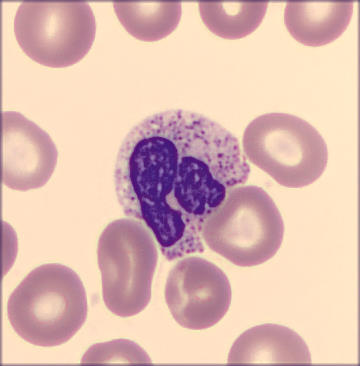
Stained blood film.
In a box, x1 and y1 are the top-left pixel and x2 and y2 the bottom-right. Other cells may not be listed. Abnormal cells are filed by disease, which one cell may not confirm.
x1=113 y1=104 x2=244 y2=260: neutrophil